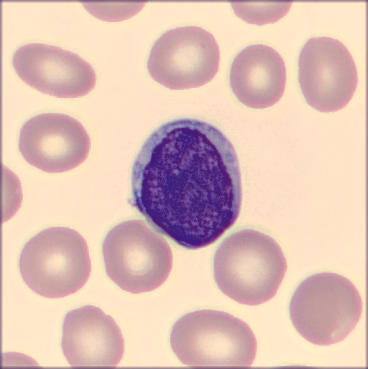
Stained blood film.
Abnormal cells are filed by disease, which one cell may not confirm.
Classified as a chronic lymphocytic leukemia cell.